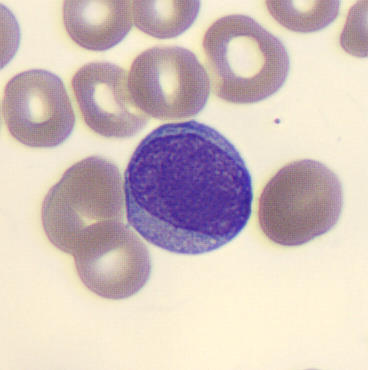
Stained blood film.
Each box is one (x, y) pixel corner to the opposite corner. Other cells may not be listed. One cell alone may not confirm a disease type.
(122, 117) to (257, 260): myeloblast